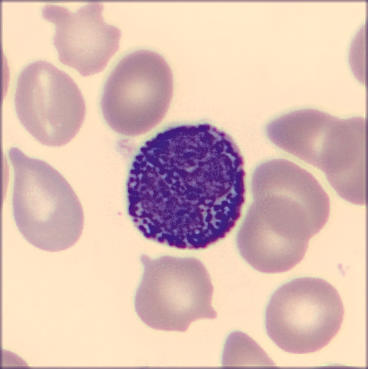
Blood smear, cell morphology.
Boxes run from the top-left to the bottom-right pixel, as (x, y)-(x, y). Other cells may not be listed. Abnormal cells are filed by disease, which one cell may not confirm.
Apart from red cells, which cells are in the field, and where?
Basophil: (123, 121)-(248, 250)